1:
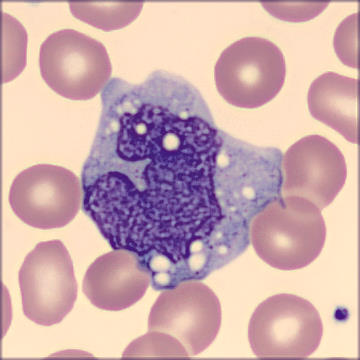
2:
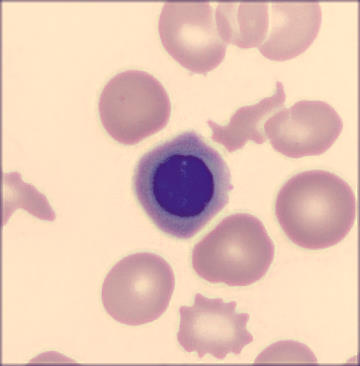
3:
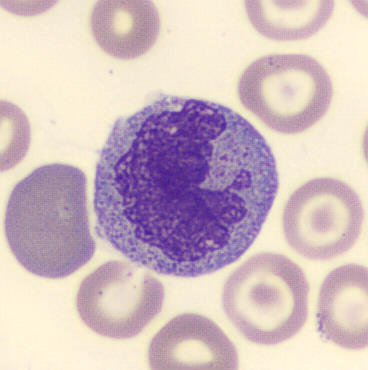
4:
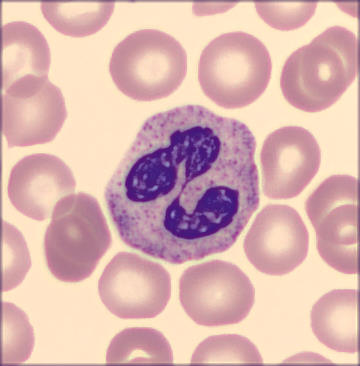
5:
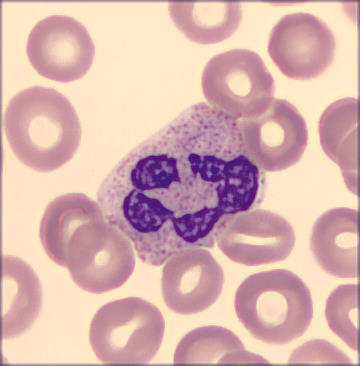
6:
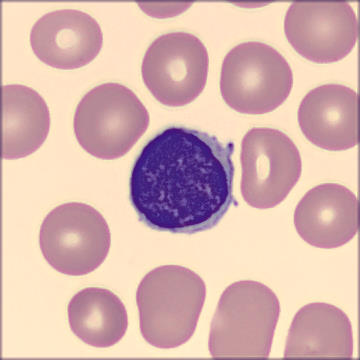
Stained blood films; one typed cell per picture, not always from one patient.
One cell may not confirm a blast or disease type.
1: monocyte
2: erythroblast
3: monocyte
4: neutrophil
5: neutrophil
6: chronic lymphocytic leukemia cell